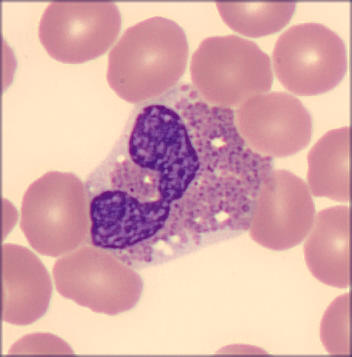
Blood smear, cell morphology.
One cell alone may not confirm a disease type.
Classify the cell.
This is an eosinophil.